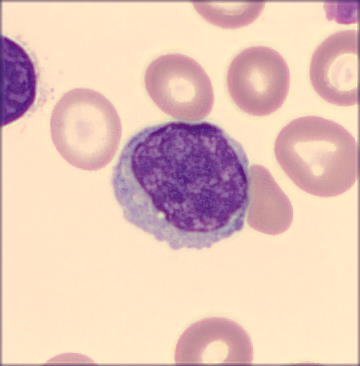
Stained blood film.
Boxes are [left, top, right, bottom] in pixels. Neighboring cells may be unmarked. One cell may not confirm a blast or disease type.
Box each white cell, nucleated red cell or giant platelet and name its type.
Chronic lymphocytic leukemia cell: [0, 32, 38, 128]
Chronic lymphocytic leukemia cell: [110, 119, 251, 253]
Lysed cell: [320, 2, 357, 27]
3 cells are marked: chronic lymphocytic leukemia cell (2) and lysed cell (1).